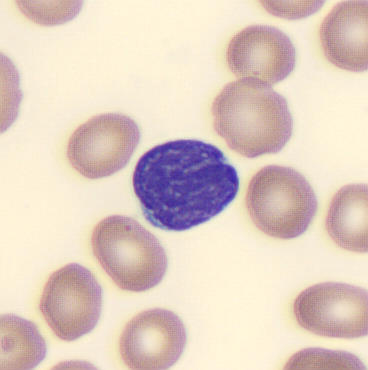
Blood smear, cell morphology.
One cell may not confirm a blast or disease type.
Lymphoblast.